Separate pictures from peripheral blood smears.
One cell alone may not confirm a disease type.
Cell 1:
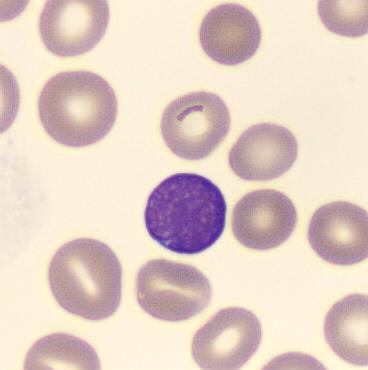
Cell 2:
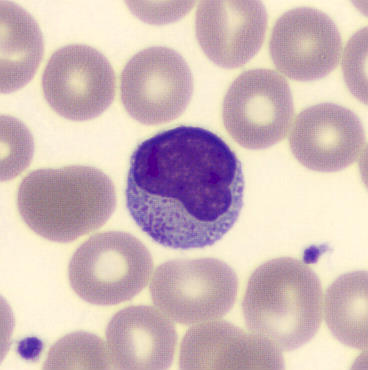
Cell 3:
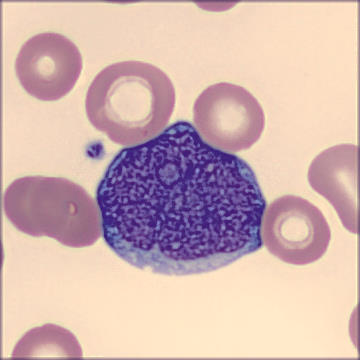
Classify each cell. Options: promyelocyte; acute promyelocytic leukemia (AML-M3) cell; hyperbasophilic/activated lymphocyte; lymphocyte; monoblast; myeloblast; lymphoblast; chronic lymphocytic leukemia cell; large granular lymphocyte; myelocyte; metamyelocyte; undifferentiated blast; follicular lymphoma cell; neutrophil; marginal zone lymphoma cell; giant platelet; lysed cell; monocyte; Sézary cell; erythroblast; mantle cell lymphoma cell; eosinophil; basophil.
Cell 1: follicular lymphoma cell
Cell 2: large granular lymphocyte
Cell 3: undifferentiated blast